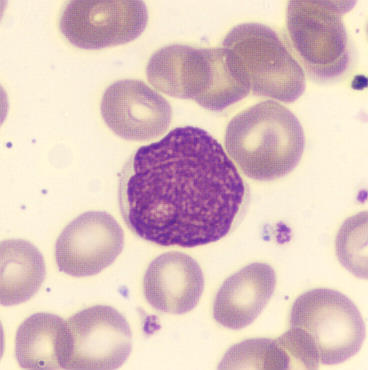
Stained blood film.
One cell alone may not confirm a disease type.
This is a lymphoblast.